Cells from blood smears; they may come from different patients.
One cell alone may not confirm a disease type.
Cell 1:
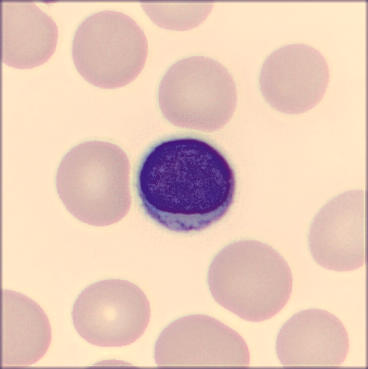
Lymphocyte.
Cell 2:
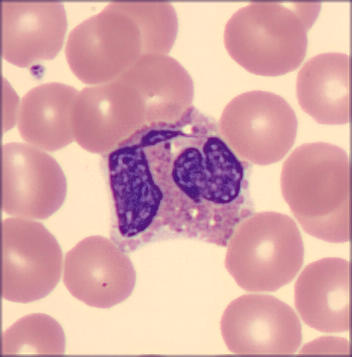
Eosinophil.
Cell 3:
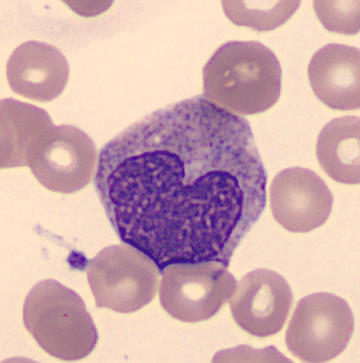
Metamyelocyte.
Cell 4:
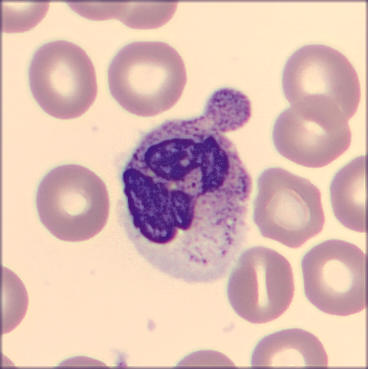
Neutrophil.
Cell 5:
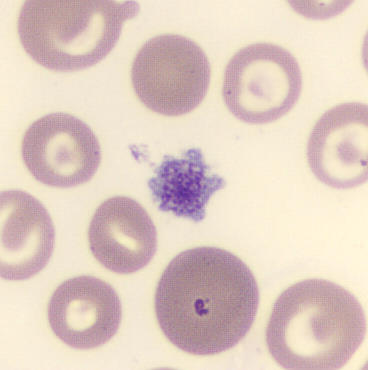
Giant platelet.
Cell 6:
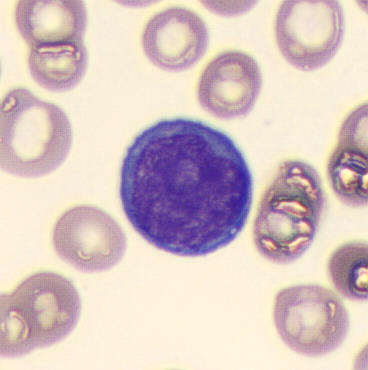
Acute promyelocytic leukemia (AML-M3) cell.